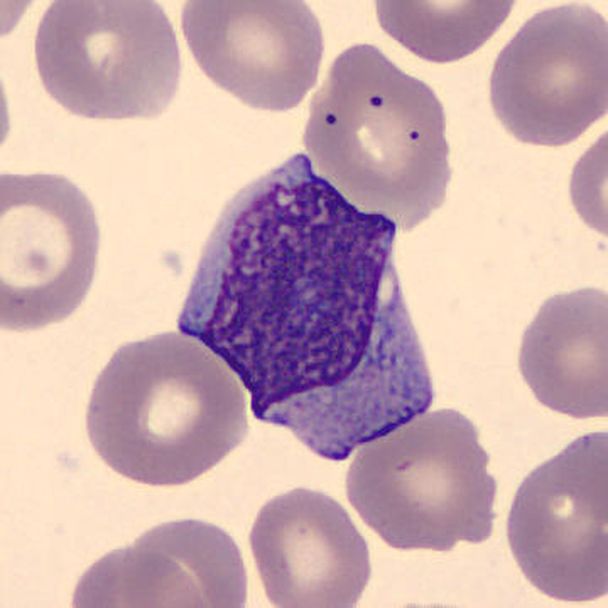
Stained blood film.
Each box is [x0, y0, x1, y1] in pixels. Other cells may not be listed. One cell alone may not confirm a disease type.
[176, 154, 433, 461]: myeloblast